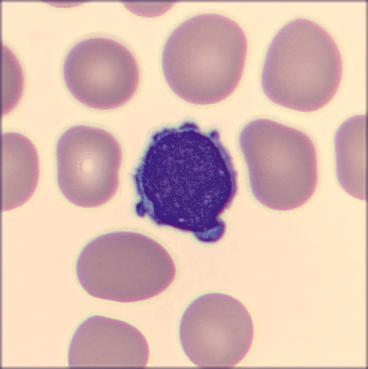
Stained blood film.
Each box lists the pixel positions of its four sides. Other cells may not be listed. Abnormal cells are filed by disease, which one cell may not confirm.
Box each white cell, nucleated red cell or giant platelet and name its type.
Lymphocyte: left=131, top=119, right=237, bottom=241